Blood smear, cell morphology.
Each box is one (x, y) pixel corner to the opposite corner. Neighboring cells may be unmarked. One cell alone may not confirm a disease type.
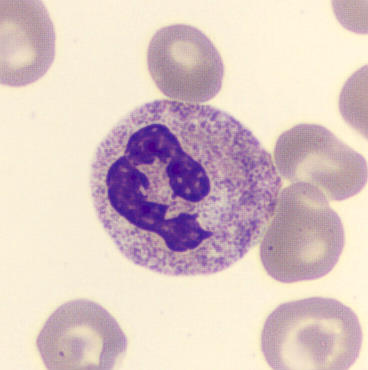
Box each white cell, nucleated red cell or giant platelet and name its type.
Neutrophil: (86, 94) to (282, 279)